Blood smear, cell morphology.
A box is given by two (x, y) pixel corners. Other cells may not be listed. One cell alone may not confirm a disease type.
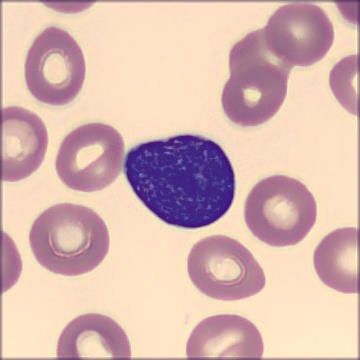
Undifferentiated blast: (124, 131)-(237, 230)